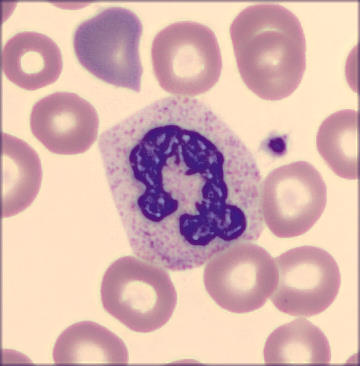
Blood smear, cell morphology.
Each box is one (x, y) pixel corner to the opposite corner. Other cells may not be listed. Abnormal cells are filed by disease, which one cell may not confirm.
Neutrophil: (98, 96) to (263, 273)